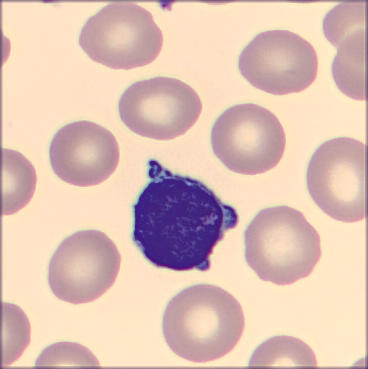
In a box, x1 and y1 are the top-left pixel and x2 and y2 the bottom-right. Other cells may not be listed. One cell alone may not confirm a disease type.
Peripheral blood smear.
Chronic lymphocytic leukemia cell: x1=129 y1=159 x2=230 y2=273